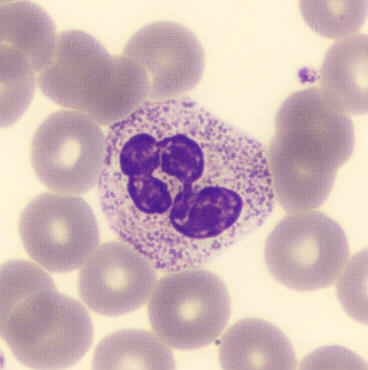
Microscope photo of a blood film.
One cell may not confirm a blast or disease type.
The cell is a neutrophil.